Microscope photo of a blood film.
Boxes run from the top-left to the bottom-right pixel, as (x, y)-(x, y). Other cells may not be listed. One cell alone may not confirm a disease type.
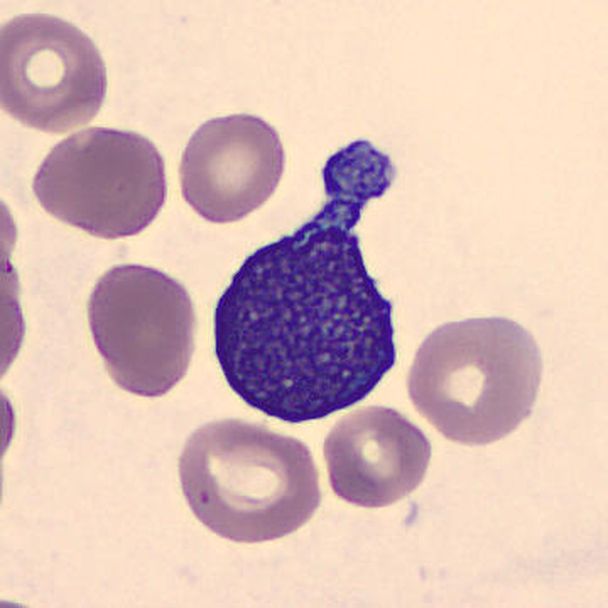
(215, 140)-(402, 360): undifferentiated blast